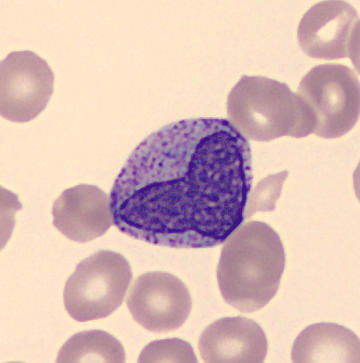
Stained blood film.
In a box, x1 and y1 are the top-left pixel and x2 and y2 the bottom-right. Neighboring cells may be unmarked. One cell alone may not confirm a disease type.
x1=107 y1=115 x2=254 y2=251: metamyelocyte